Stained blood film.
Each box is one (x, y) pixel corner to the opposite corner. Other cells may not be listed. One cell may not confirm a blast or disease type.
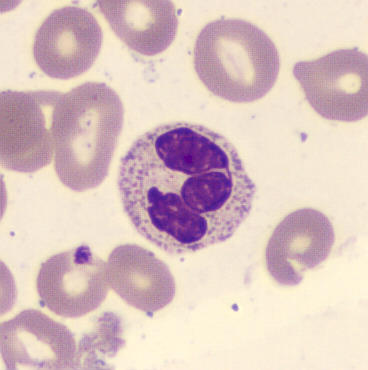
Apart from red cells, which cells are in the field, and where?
Neutrophil: (116, 119) to (256, 258)